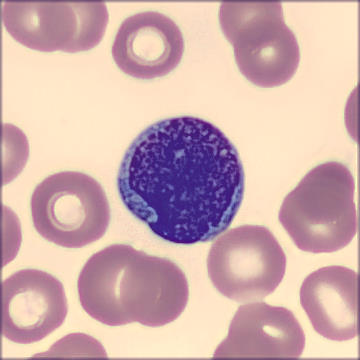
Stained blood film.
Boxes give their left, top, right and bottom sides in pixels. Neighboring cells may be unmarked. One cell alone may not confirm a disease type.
left=115, top=113, right=248, bottom=245: myeloblast